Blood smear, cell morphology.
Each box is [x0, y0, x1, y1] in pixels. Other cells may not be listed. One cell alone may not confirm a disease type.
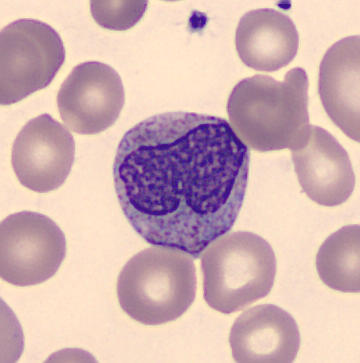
Metamyelocyte: [111, 108, 251, 258]